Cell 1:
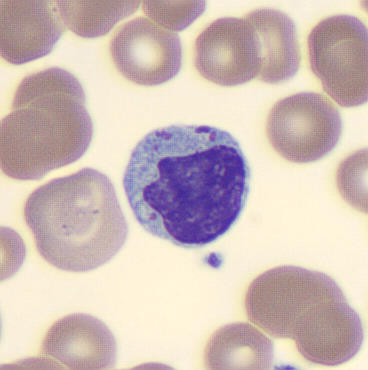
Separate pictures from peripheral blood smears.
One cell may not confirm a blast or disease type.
Large granular lymphocyte.
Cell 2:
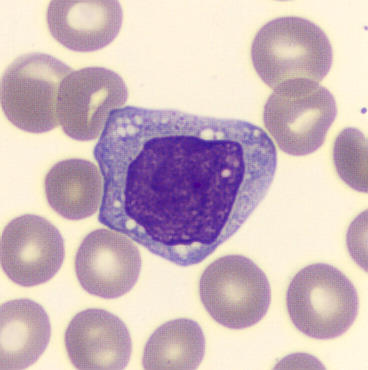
Monocyte.
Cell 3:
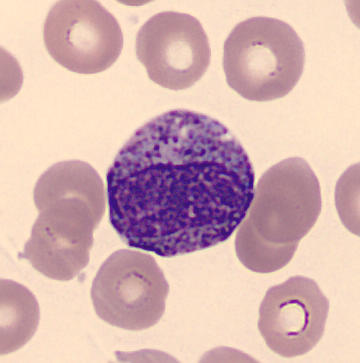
Myelocyte.
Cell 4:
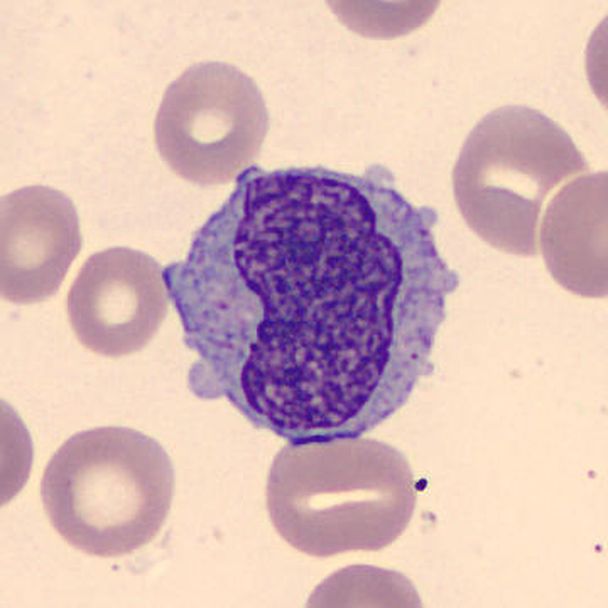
Monoblast.
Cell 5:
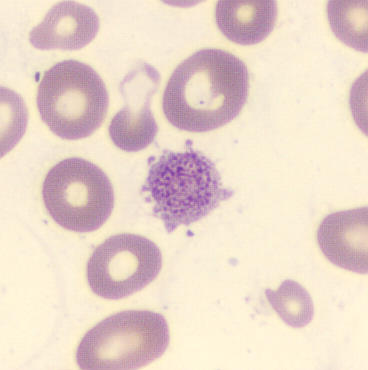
Giant platelet.
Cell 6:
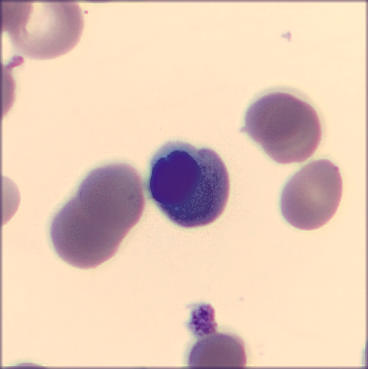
Erythroblast.